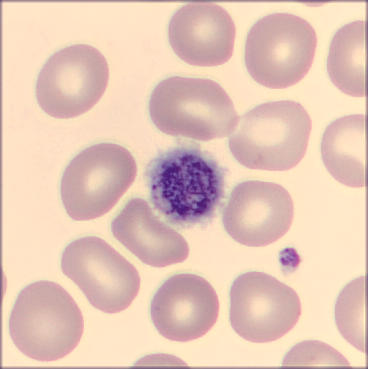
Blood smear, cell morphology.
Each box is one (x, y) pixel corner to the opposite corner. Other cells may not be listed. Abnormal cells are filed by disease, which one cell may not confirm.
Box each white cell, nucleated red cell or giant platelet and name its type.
Giant platelet: (145, 148) to (223, 224)